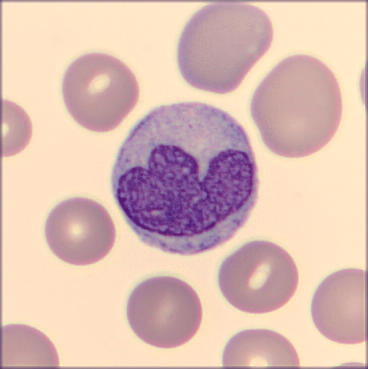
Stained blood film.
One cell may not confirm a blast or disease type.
The cell is a monocyte.